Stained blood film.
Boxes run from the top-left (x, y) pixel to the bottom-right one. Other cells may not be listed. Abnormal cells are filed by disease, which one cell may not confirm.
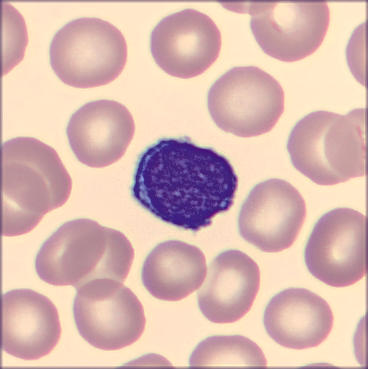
(129, 134) to (238, 230): lymphocyte